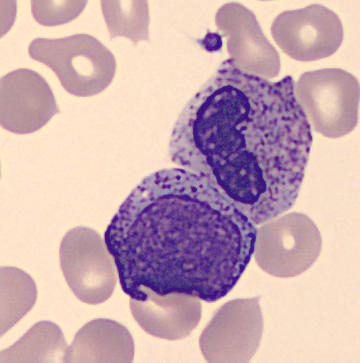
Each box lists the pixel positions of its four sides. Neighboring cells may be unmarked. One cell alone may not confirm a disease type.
Blood smear, cell morphology.
left=102, top=167, right=255, bottom=309: myelocyte